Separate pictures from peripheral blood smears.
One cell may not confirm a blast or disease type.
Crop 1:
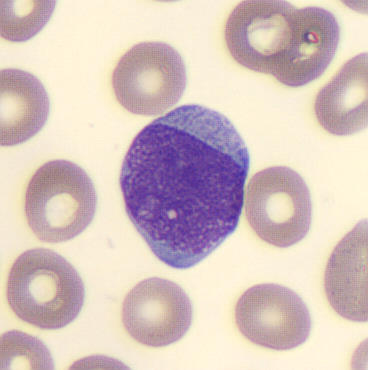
Myeloblast.
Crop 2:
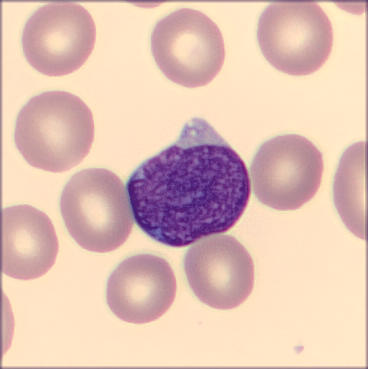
Lymphoblast.
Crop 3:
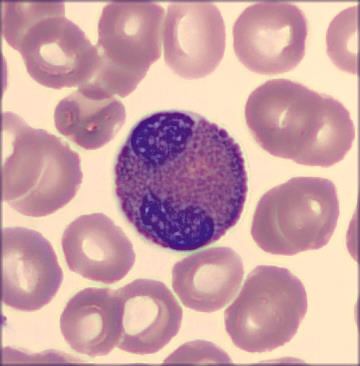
Eosinophil.
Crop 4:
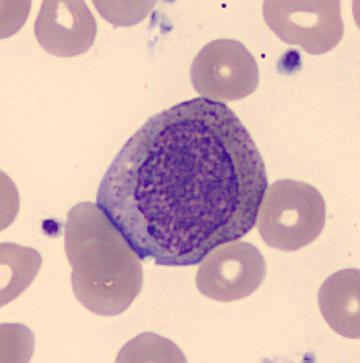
Myelocyte.